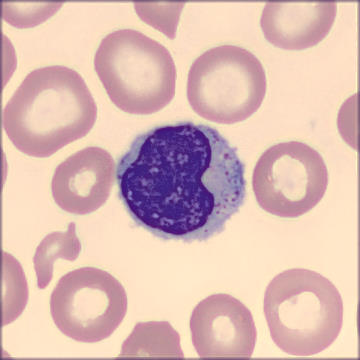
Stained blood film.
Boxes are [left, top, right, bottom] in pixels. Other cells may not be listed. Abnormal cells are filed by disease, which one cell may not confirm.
[115, 119, 247, 245]: large granular lymphocyte